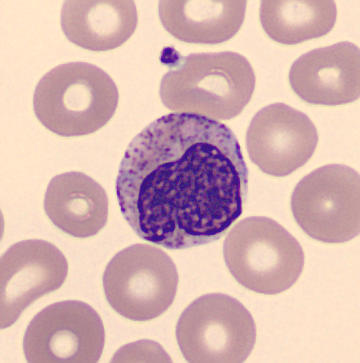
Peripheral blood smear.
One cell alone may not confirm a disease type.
Cell type: metamyelocyte.